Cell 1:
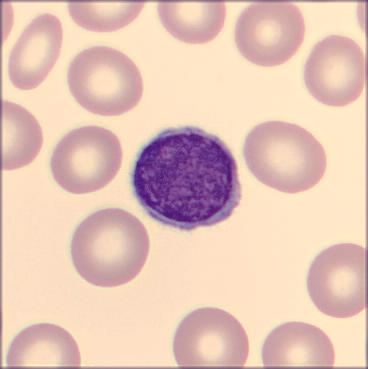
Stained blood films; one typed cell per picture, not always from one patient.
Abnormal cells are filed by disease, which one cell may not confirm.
Marginal zone lymphoma cell.
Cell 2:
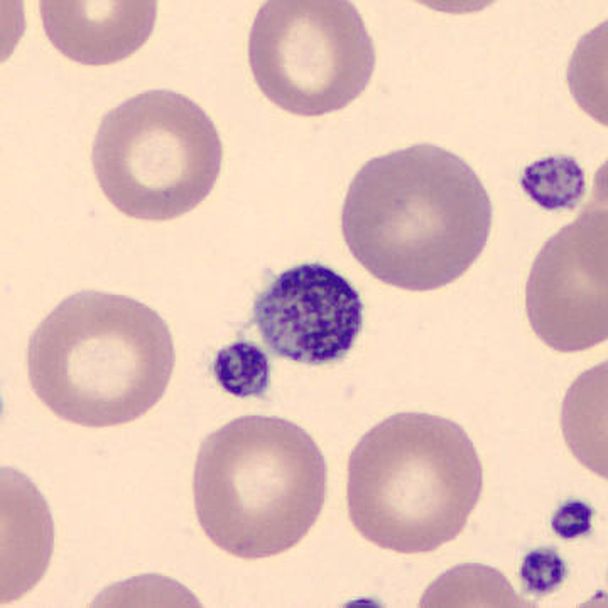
Giant platelet.
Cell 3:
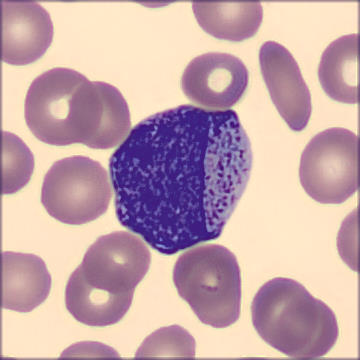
Acute promyelocytic leukemia (AML-M3) cell.
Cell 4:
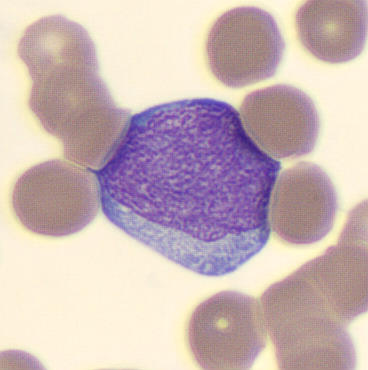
Undifferentiated blast.
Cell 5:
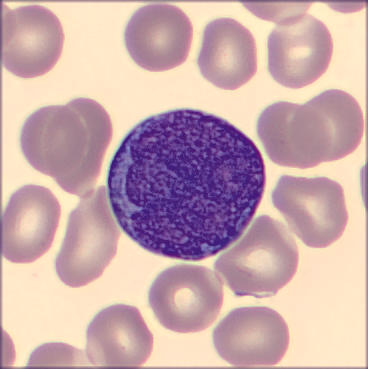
Myeloblast.
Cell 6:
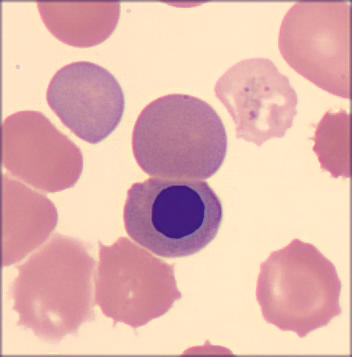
Erythroblast.